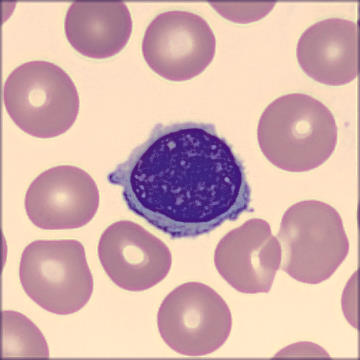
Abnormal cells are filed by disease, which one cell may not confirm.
Blood smear, cell morphology.
Chronic lymphocytic leukemia cell.